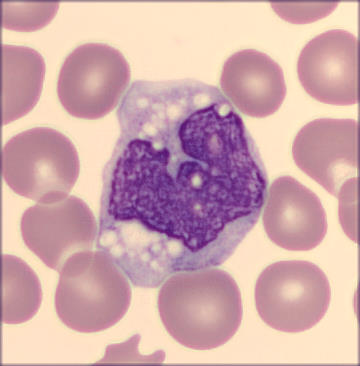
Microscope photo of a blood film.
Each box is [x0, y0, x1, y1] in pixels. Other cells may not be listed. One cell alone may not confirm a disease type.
Monocyte: [97, 76, 266, 287]